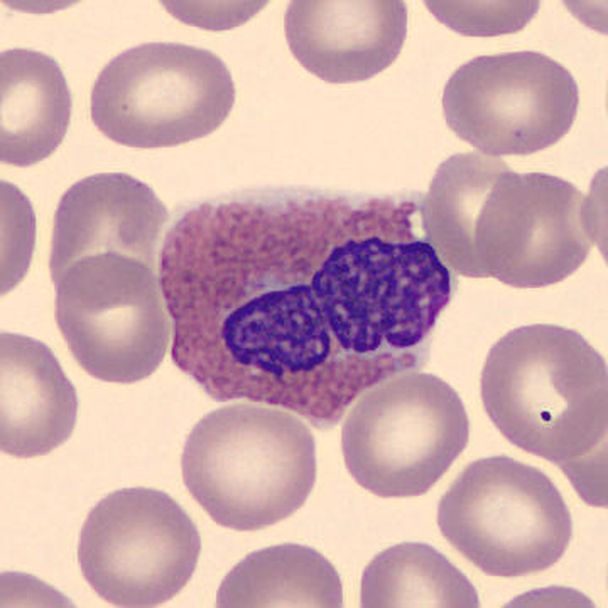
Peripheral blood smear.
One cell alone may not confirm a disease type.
Cell type: eosinophil.